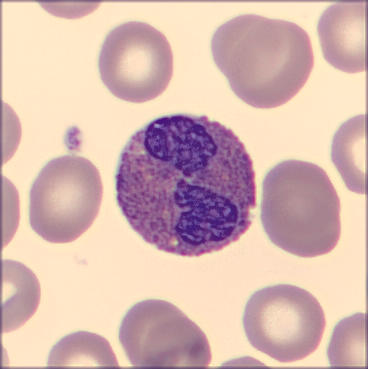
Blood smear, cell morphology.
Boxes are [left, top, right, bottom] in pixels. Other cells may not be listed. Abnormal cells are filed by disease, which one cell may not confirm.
Eosinophil: [113, 111, 257, 260]